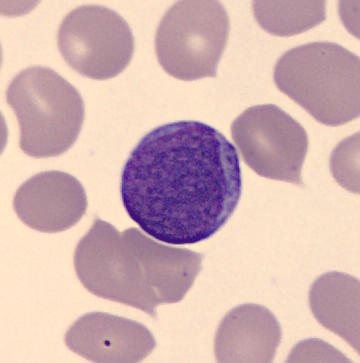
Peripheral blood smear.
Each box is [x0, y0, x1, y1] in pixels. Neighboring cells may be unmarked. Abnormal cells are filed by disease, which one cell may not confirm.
Undifferentiated blast: [118, 118, 244, 247]